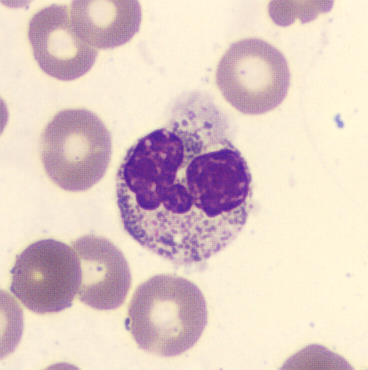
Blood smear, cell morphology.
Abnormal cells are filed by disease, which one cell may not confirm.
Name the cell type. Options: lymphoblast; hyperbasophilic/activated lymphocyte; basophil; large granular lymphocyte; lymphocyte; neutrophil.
The cell is a neutrophil.